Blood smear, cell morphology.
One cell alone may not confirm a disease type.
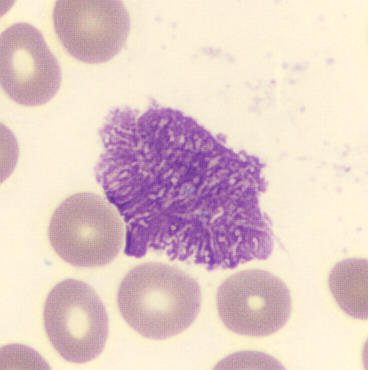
Lysed cell.